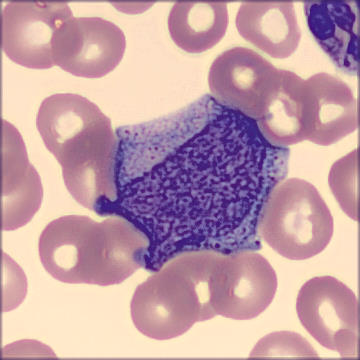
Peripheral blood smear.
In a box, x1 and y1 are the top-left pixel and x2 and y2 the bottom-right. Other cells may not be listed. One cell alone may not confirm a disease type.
Promyelocyte: x1=104 y1=94 x2=288 y2=271